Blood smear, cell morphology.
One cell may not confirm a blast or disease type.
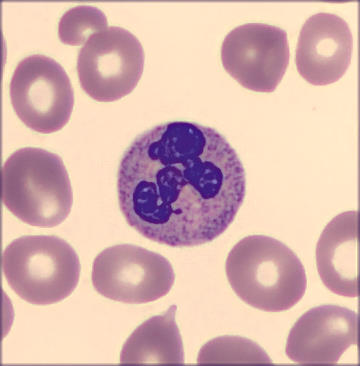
Neutrophil.